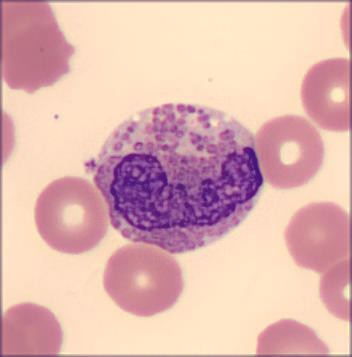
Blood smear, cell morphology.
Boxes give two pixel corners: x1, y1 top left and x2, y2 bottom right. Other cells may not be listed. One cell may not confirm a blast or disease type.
x1=94 y1=101 x2=266 y2=255: eosinophil